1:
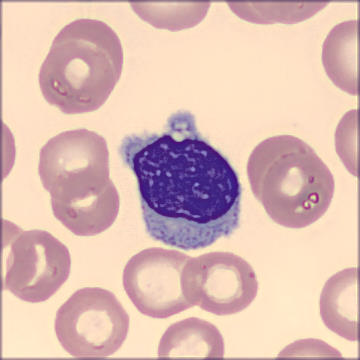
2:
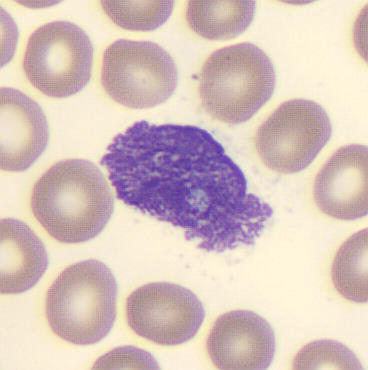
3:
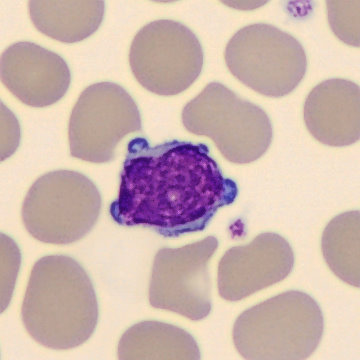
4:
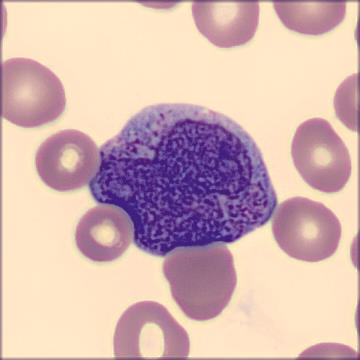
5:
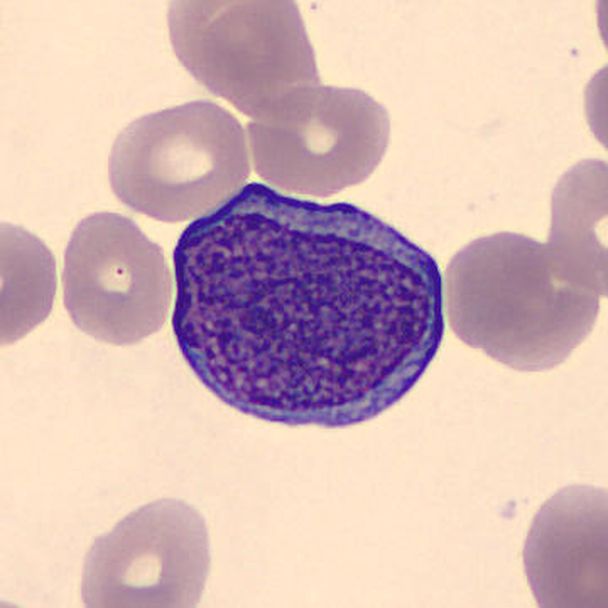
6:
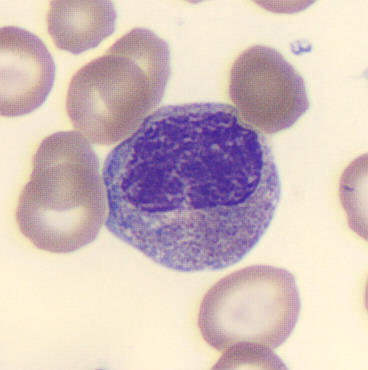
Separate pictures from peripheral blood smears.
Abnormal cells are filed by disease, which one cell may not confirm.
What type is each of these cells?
1: large granular lymphocyte
2: lysed cell
3: chronic lymphocytic leukemia cell
4: acute promyelocytic leukemia (AML-M3) cell
5: myeloblast
6: myelocyte